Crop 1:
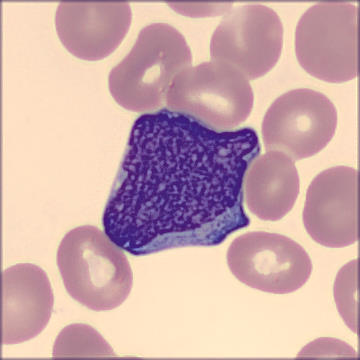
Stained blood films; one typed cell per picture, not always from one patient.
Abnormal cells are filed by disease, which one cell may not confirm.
Undifferentiated blast.
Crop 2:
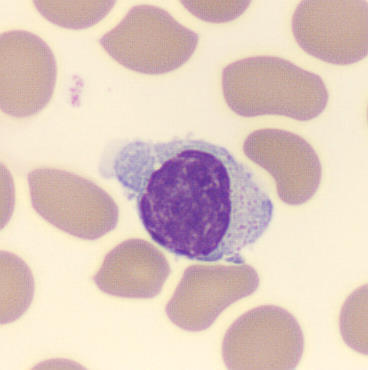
Large granular lymphocyte.
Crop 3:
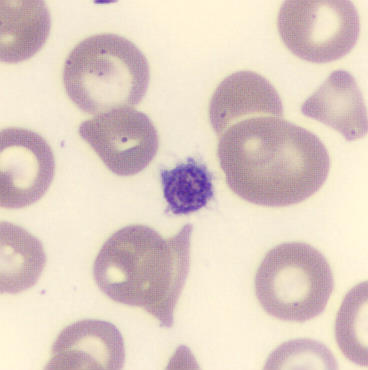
Giant platelet.
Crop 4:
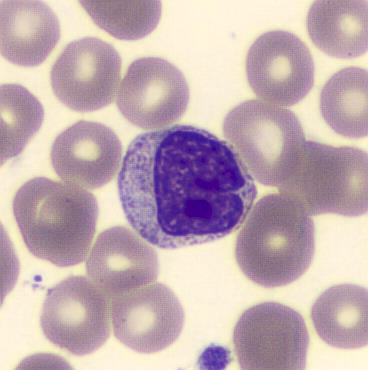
Metamyelocyte.